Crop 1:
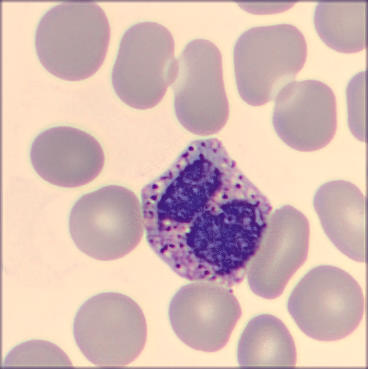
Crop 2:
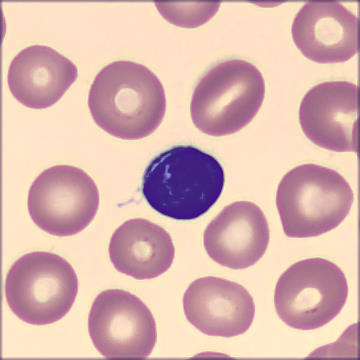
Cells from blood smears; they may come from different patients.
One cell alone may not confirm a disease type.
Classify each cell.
Crop 1: basophil
Crop 2: chronic lymphocytic leukemia cell